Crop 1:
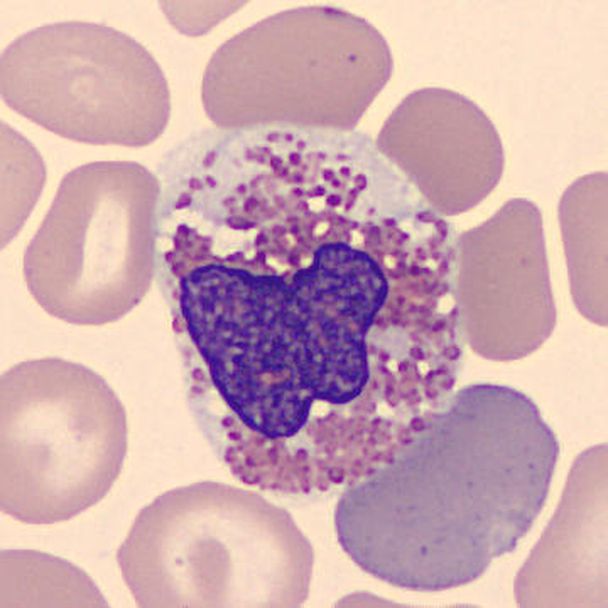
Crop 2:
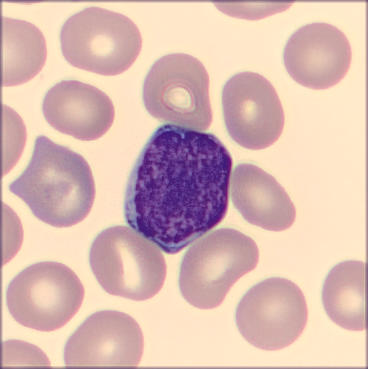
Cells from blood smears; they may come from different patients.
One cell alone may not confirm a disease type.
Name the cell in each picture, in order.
Crop 1: eosinophil
Crop 2: chronic lymphocytic leukemia cell